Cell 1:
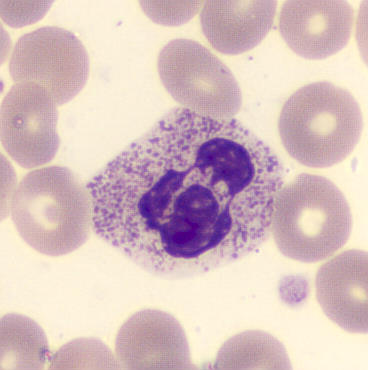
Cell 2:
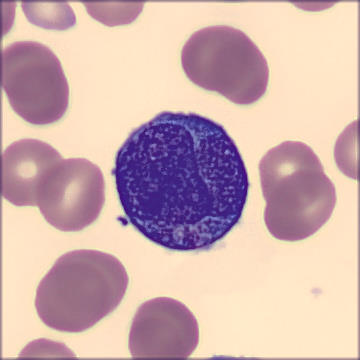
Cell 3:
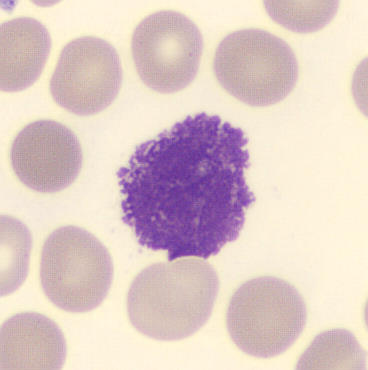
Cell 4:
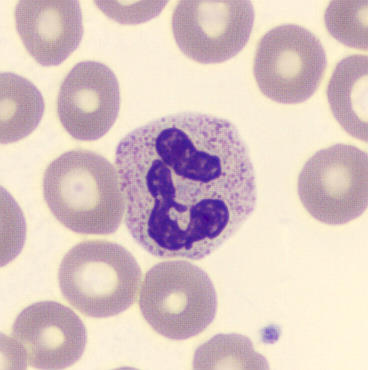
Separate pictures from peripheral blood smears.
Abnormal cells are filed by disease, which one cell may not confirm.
Cell 1: neutrophil
Cell 2: acute promyelocytic leukemia (AML-M3) cell
Cell 3: lysed cell
Cell 4: neutrophil